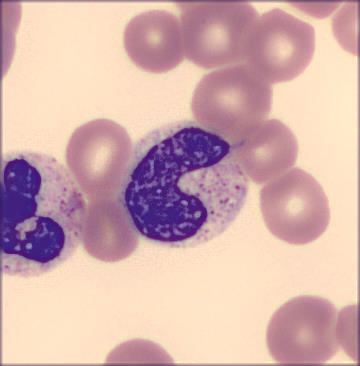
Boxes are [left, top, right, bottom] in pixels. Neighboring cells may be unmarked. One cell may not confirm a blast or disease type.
Blood smear, cell morphology.
Neutrophil: [1, 139, 86, 271]
Neutrophil: [120, 120, 249, 250]